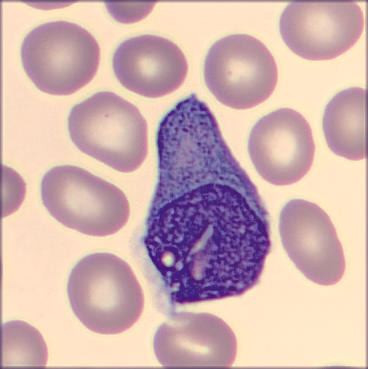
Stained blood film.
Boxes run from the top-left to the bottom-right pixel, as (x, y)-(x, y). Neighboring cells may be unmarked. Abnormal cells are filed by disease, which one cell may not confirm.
Monocyte: (137, 93)-(273, 309)